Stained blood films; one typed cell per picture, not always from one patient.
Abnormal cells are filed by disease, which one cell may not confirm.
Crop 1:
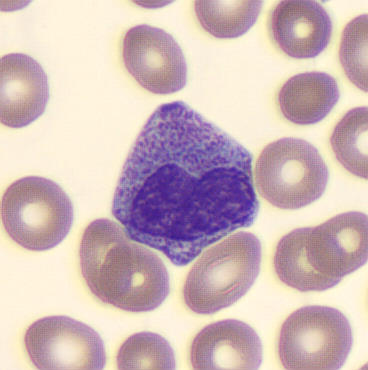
Metamyelocyte.
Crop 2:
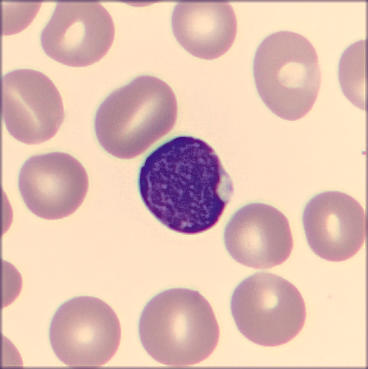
Lymphocyte.
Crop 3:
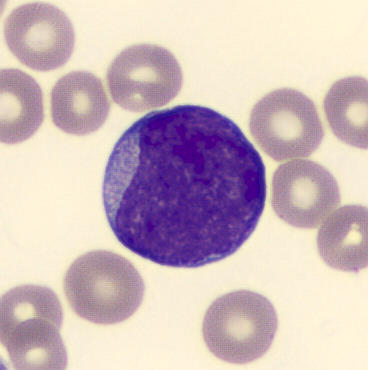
Undifferentiated blast.